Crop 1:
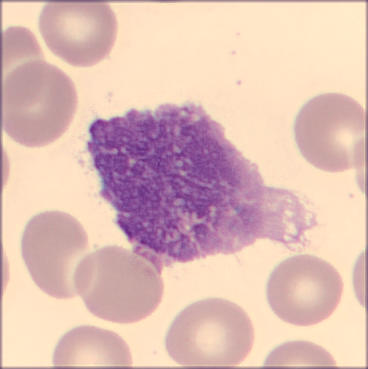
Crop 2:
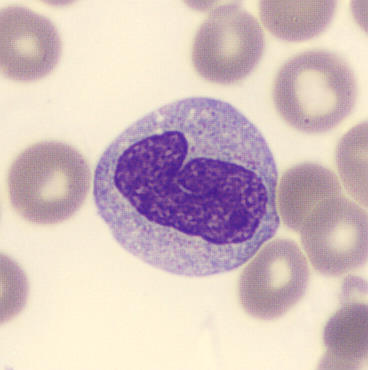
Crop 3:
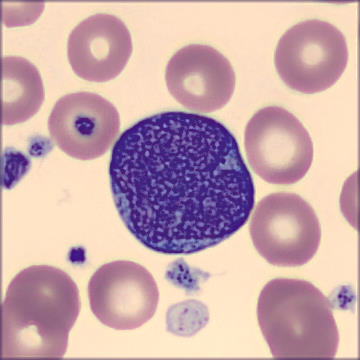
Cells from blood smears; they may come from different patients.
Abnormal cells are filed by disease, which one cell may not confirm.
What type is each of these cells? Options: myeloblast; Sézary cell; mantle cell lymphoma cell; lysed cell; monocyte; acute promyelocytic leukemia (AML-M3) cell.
Crop 1: lysed cell
Crop 2: monocyte
Crop 3: myeloblast